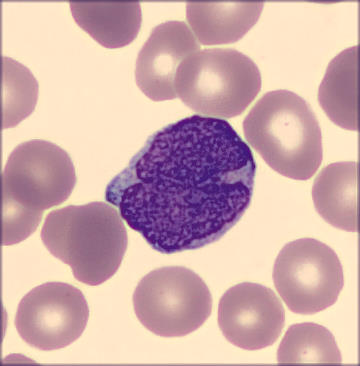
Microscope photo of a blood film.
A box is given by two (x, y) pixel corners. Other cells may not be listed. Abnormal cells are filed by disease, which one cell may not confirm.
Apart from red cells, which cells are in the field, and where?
Acute promyelocytic leukemia (AML-M3) cell: (104, 114)-(258, 256)